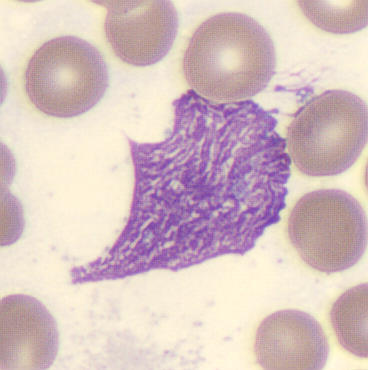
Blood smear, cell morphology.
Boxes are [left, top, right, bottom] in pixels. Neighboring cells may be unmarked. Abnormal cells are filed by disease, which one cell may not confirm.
[89, 85, 294, 275]: lysed cell